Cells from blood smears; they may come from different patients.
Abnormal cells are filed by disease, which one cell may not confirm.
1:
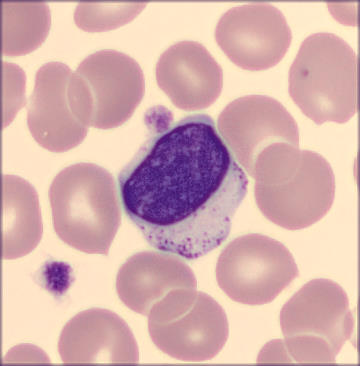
Large granular lymphocyte.
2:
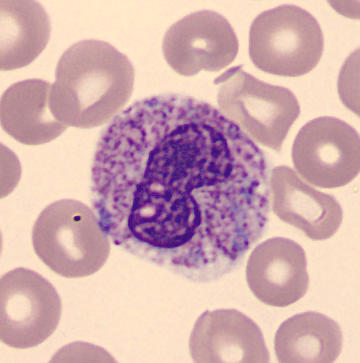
Metamyelocyte.